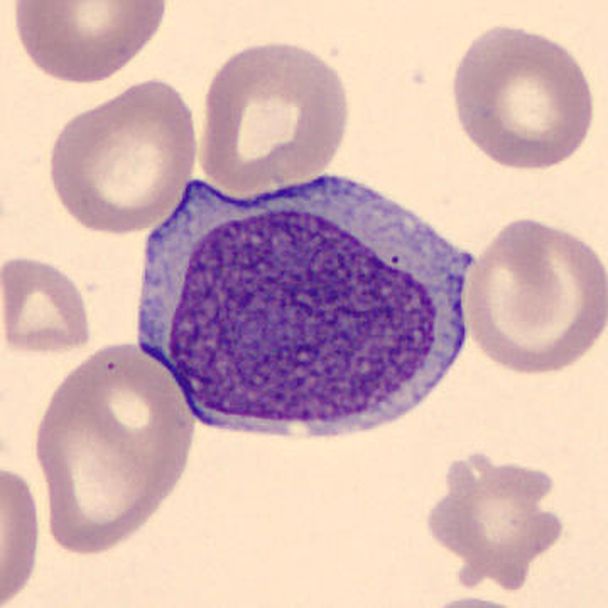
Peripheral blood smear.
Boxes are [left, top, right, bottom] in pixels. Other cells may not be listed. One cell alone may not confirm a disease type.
[137, 172, 466, 443]: myeloblast